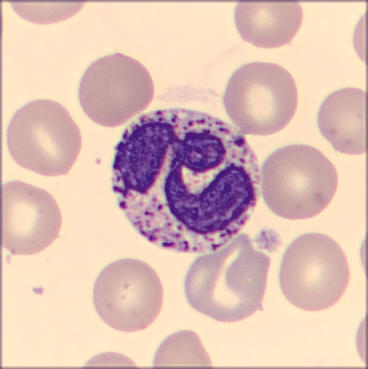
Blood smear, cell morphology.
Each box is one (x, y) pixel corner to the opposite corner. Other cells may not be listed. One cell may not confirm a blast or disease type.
(108, 103) to (258, 255): basophil